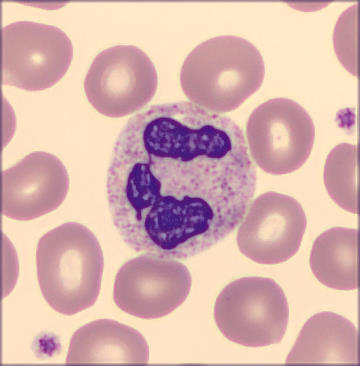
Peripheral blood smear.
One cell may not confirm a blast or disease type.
This is a neutrophil.